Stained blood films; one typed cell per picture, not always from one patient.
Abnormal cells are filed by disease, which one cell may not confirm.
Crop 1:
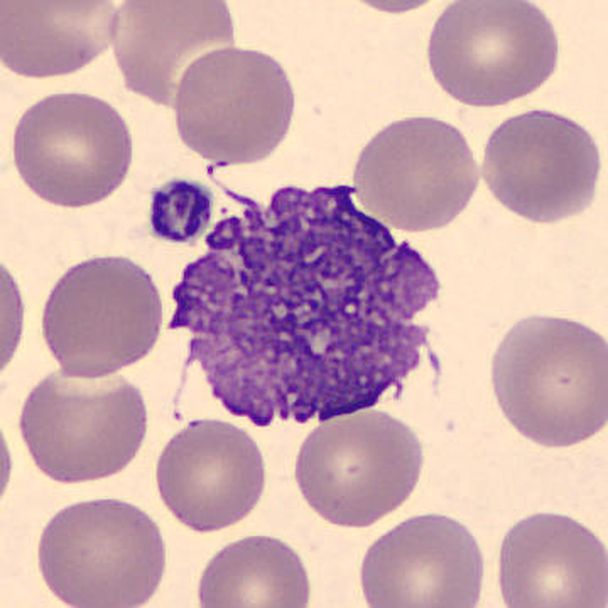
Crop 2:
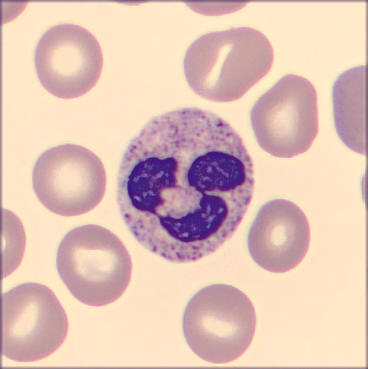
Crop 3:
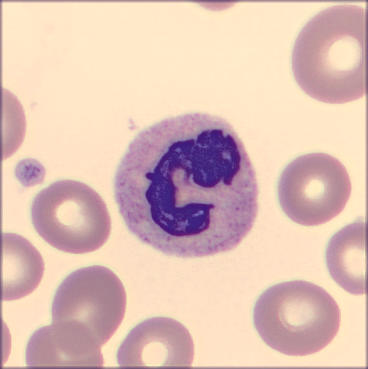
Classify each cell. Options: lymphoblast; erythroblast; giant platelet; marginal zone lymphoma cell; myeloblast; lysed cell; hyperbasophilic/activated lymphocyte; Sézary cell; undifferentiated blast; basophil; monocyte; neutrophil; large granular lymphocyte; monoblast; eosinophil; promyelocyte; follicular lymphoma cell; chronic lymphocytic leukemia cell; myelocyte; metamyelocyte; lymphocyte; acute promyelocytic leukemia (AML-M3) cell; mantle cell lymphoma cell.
Crop 1: lysed cell
Crop 2: neutrophil
Crop 3: neutrophil